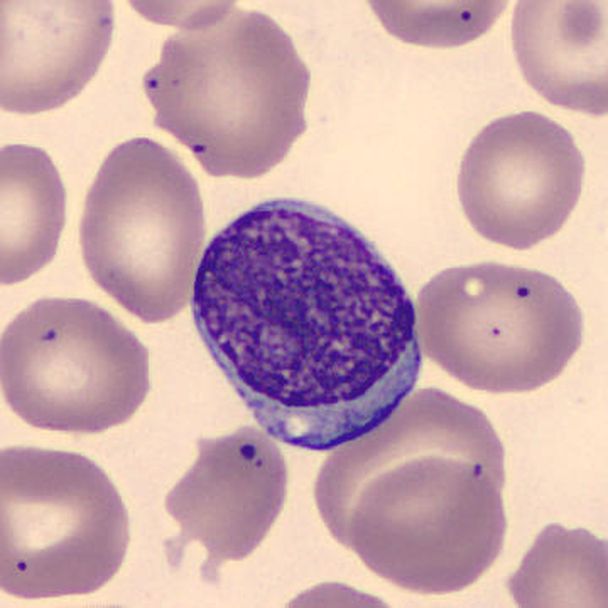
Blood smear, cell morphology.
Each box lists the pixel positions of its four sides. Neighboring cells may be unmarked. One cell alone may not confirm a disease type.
Myeloblast: left=187, top=195, right=423, bottom=452